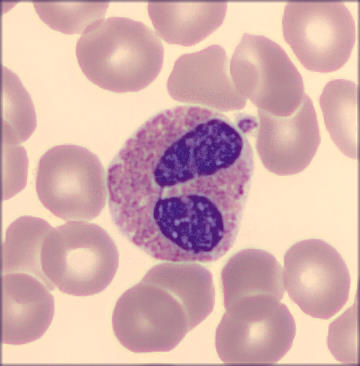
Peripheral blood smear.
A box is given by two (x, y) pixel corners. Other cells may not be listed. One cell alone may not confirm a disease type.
(103, 105)-(253, 264): eosinophil